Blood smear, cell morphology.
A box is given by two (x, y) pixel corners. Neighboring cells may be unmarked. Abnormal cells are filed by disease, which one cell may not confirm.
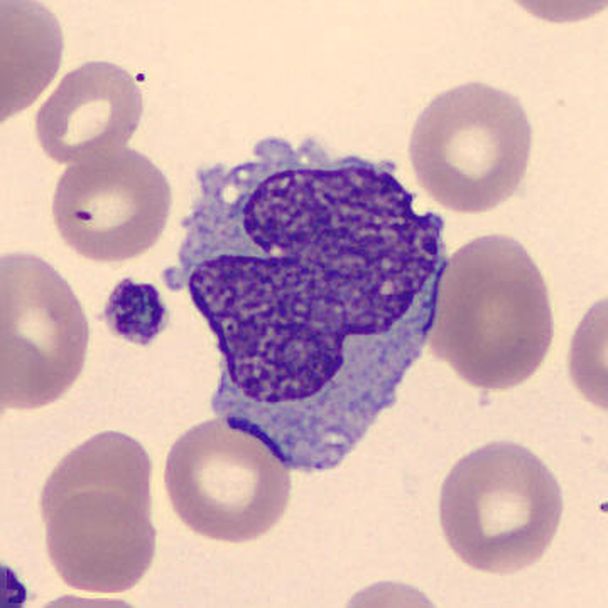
Monoblast: (179, 134)-(447, 475)